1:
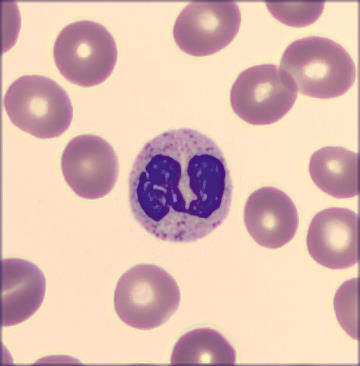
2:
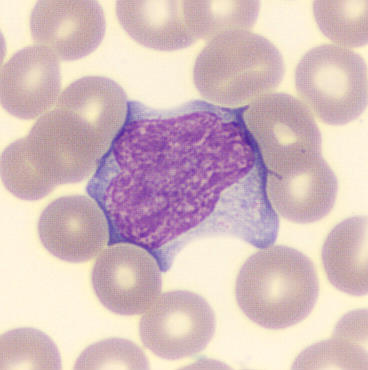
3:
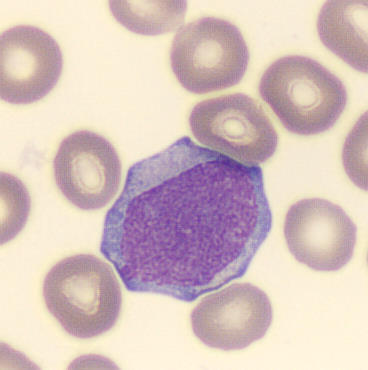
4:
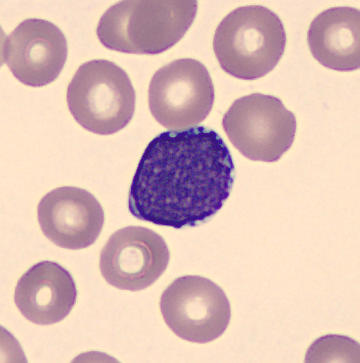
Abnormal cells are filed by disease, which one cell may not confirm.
Stained blood films; one typed cell per picture, not always from one patient.
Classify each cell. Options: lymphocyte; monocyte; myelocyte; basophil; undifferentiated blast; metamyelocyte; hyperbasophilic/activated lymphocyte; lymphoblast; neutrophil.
1: neutrophil
2: hyperbasophilic/activated lymphocyte
3: undifferentiated blast
4: lymphoblast